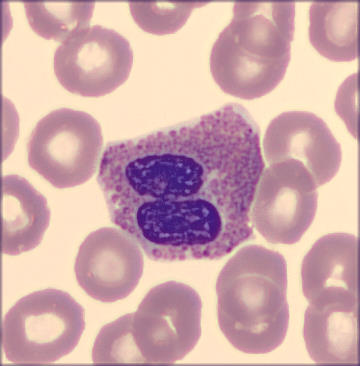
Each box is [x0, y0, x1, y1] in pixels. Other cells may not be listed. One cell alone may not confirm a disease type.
Microscope photo of a blood film.
Eosinophil: [97, 107, 265, 264]